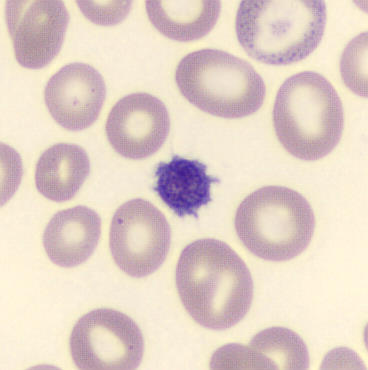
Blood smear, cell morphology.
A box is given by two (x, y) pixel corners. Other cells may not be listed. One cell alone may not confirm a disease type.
(150, 155)-(215, 219): giant platelet